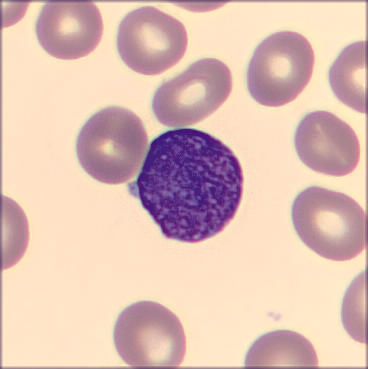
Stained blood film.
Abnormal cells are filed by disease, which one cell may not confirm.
Lymphoblast.